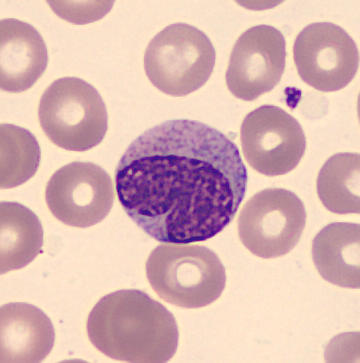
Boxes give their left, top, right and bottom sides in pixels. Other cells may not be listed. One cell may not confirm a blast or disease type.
Stained blood film.
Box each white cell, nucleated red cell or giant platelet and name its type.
Metamyelocyte: left=113, top=116, right=249, bottom=245